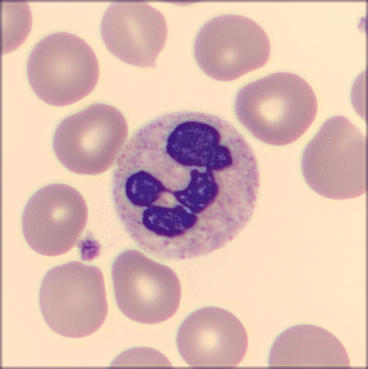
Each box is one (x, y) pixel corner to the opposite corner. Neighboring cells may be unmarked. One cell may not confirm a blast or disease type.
Stained blood film.
(111, 107) to (259, 259): neutrophil